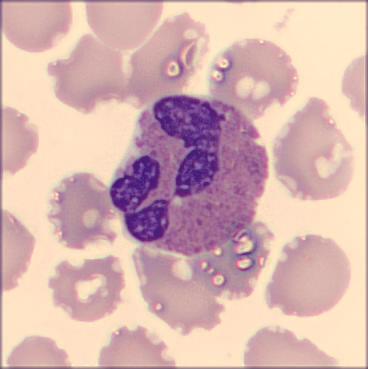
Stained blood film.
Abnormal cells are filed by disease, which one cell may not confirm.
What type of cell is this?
Eosinophil.